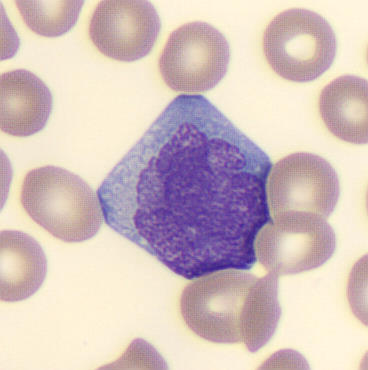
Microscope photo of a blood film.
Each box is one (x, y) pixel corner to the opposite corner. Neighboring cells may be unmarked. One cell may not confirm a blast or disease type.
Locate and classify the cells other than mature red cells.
Undifferentiated blast: (93, 91) to (278, 280)